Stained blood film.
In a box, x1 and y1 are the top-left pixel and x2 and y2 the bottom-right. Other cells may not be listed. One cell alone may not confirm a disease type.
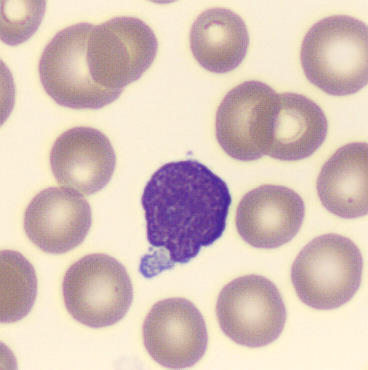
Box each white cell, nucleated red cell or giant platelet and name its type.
Lymphoblast: x1=135 y1=155 x2=233 y2=278